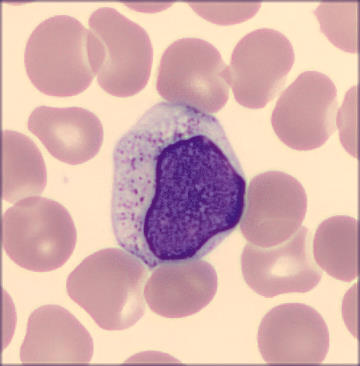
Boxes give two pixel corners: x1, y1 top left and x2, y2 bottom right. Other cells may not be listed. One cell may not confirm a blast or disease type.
Microscope photo of a blood film.
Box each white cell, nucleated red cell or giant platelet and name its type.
Large granular lymphocyte: x1=107 y1=101 x2=247 y2=269